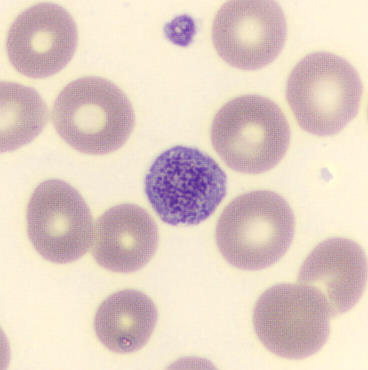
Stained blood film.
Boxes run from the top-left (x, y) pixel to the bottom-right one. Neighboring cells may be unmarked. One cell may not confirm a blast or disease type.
Giant platelet: (144, 144) to (227, 226)